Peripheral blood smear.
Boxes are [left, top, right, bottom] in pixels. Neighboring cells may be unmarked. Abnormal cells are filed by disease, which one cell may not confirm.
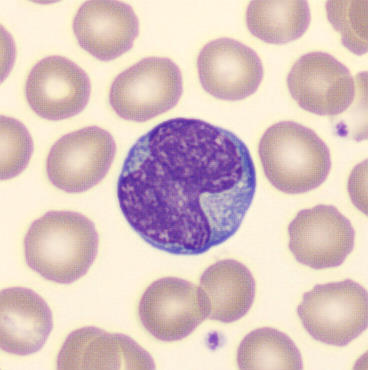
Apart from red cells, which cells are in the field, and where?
Hyperbasophilic/activated lymphocyte: [113, 113, 261, 260]